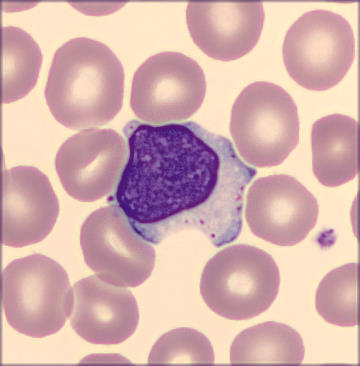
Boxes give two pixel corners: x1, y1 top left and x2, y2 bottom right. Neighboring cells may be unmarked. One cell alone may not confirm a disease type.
Stained blood film.
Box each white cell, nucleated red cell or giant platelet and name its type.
Large granular lymphocyte: x1=112 y1=118 x2=245 y2=249